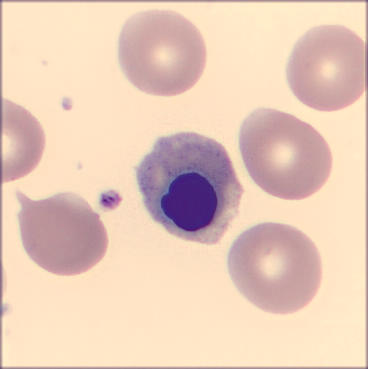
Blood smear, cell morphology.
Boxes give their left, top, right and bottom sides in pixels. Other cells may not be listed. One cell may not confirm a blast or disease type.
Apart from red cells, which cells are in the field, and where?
Erythroblast: left=135, top=131, right=241, bottom=245